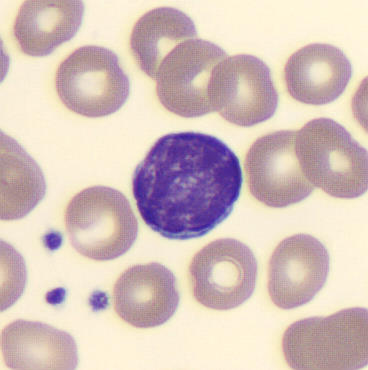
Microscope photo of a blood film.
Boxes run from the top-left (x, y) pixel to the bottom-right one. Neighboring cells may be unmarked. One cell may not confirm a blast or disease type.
Chronic lymphocytic leukemia cell: (129, 126) to (244, 241)